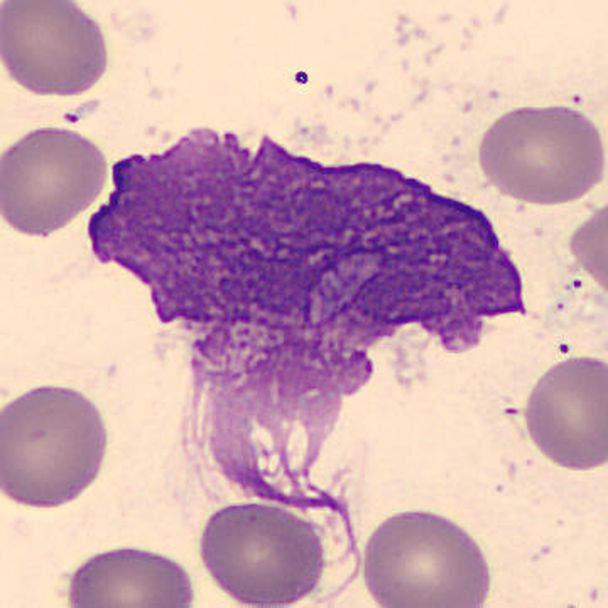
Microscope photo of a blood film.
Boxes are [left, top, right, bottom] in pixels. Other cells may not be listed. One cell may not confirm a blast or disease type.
[90, 124, 516, 514]: lysed cell